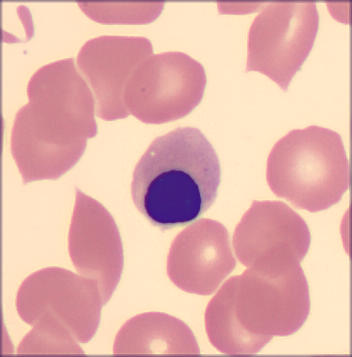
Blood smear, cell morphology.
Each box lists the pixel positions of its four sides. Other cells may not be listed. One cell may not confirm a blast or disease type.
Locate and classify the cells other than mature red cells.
Erythroblast: left=130, top=128, right=222, bottom=227